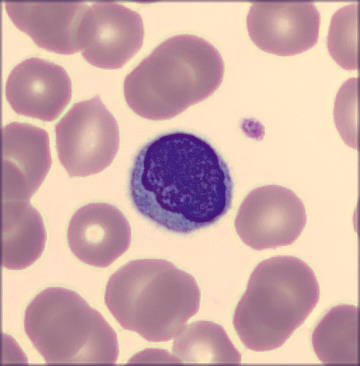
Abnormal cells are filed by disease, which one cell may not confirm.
Microscope photo of a blood film.
Lymphocyte.